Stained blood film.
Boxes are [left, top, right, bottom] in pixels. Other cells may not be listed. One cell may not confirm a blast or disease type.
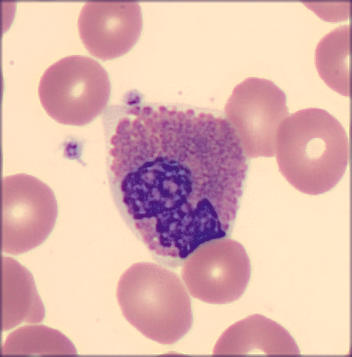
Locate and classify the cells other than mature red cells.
Eosinophil: [107, 99, 249, 263]